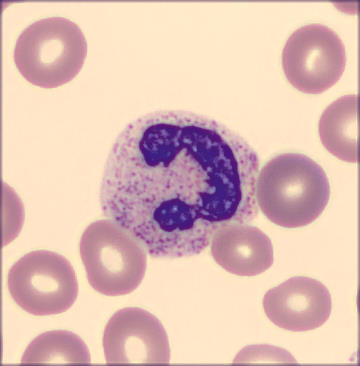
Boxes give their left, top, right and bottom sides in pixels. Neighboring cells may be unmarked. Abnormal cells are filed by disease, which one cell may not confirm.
Stained blood film.
Neutrophil: left=98, top=105, right=257, bottom=259